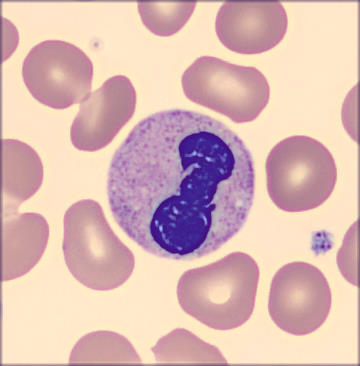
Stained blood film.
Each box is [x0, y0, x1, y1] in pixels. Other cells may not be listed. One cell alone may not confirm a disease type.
Neutrophil: [105, 107, 256, 262]